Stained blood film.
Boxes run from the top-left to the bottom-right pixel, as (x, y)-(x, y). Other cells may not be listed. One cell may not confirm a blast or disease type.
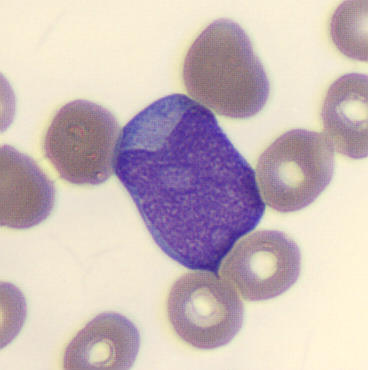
(111, 91)-(266, 272): myeloblast